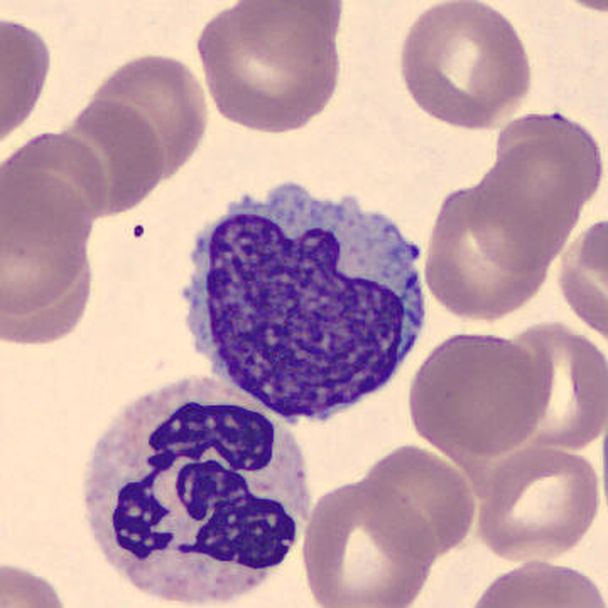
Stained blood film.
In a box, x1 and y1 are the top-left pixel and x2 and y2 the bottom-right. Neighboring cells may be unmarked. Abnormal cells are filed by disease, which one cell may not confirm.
x1=81 y1=372 x2=312 y2=608: neutrophil
x1=201 y1=188 x2=413 y2=408: lymphocyte